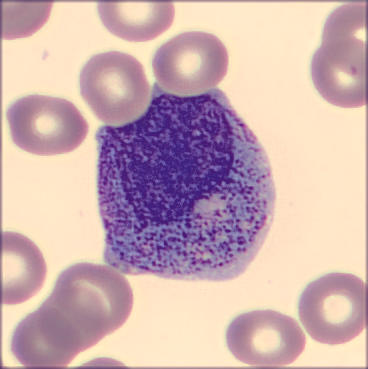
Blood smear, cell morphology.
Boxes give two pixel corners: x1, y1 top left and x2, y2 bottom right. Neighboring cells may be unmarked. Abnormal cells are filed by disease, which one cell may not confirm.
x1=91 y1=78 x2=276 y2=283: promyelocyte